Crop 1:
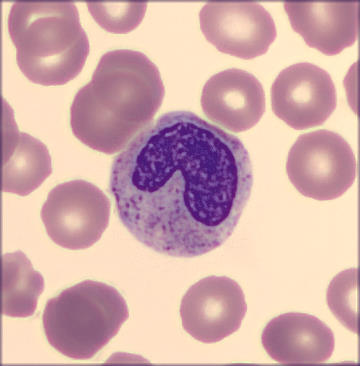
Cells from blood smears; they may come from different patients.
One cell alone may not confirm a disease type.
Metamyelocyte.
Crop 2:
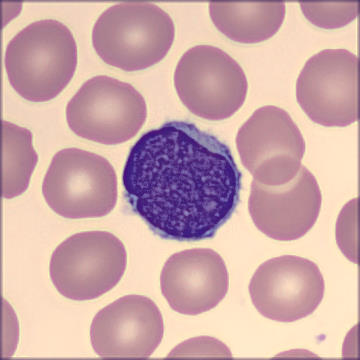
Chronic lymphocytic leukemia cell.
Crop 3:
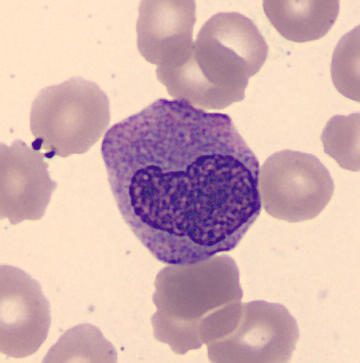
Metamyelocyte.
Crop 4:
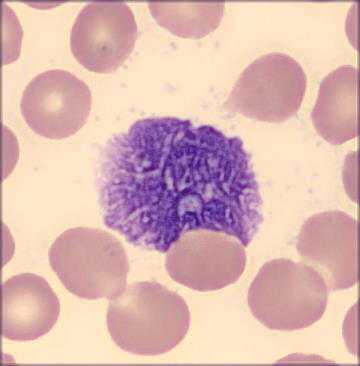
Lysed cell.